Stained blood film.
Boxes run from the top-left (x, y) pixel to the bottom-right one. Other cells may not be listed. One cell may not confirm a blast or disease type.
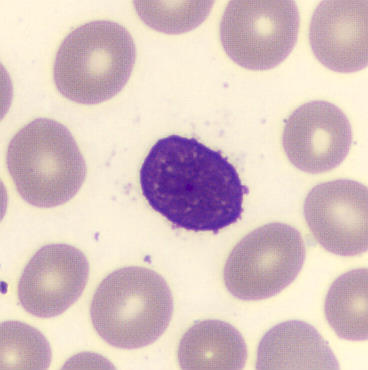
Lysed cell: (138, 133) to (247, 235)